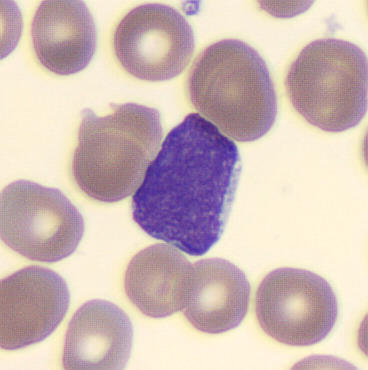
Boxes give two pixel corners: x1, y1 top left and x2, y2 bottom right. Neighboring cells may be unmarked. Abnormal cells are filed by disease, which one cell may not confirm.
Blood smear, cell morphology.
Undifferentiated blast: x1=129 y1=111 x2=246 y2=258